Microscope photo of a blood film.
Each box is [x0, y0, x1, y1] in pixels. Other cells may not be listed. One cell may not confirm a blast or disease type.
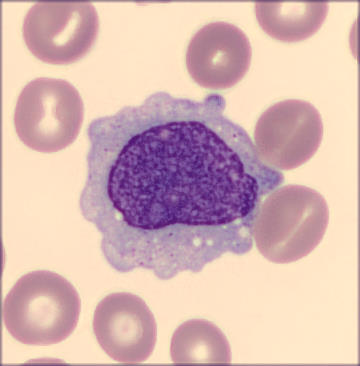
Monocyte: [77, 89, 276, 280]